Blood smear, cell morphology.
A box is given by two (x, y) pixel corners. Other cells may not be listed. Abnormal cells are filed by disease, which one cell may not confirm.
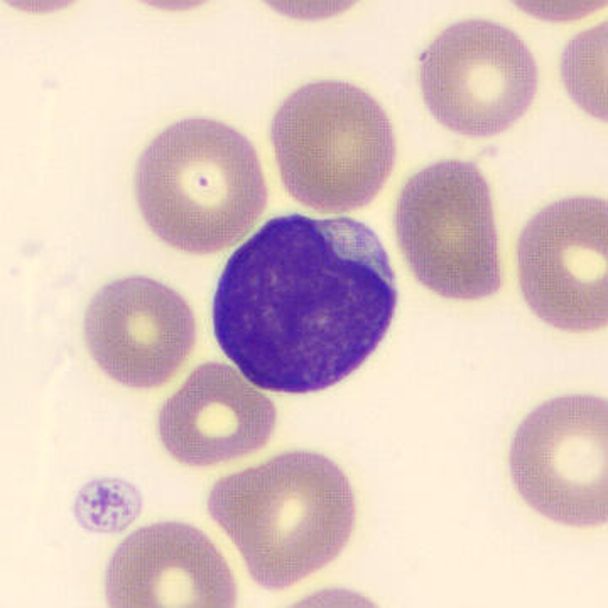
Myeloblast: (211, 210)-(400, 395)